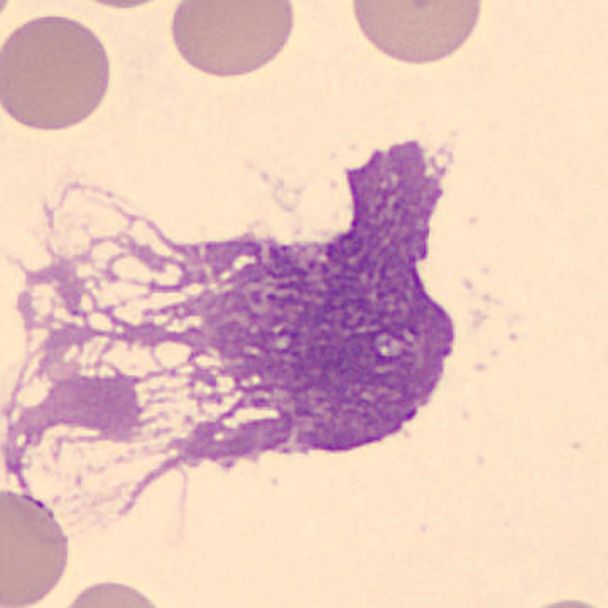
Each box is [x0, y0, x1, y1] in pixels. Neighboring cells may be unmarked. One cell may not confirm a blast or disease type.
Peripheral blood smear.
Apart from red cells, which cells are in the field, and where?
Lysed cell: [5, 183, 449, 551]